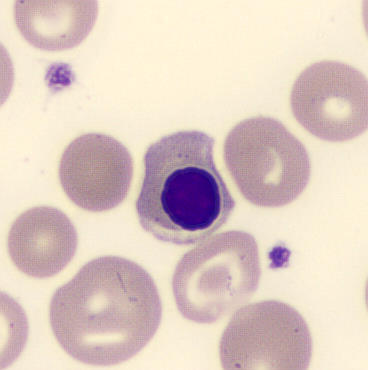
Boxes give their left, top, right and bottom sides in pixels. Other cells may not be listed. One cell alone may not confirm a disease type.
Stained blood film.
Erythroblast: left=134, top=127, right=233, bottom=246